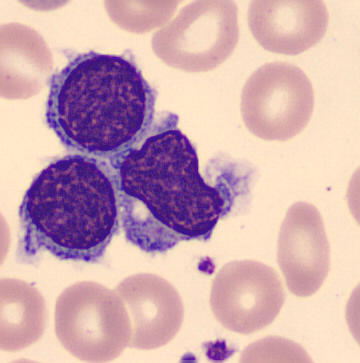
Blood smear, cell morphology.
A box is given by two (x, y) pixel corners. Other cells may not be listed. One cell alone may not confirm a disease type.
3 cells are marked: marginal zone lymphoma cell (3).
Marginal zone lymphoma cell: (18, 153)-(120, 263)
Marginal zone lymphoma cell: (44, 48)-(156, 156)
Marginal zone lymphoma cell: (110, 112)-(245, 255)